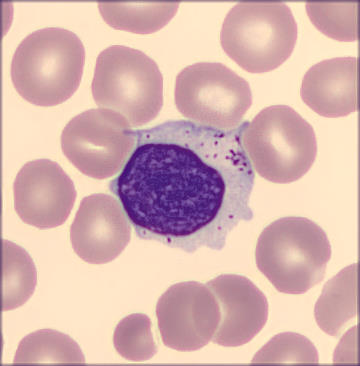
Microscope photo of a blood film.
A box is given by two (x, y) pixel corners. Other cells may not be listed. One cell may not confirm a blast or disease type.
(113, 118)-(255, 256): large granular lymphocyte